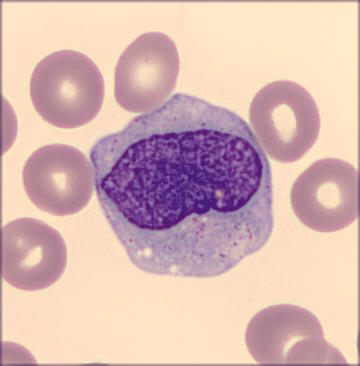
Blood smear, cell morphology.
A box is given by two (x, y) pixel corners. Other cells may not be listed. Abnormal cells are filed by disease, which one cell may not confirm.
Monocyte: (88, 91)-(276, 278)